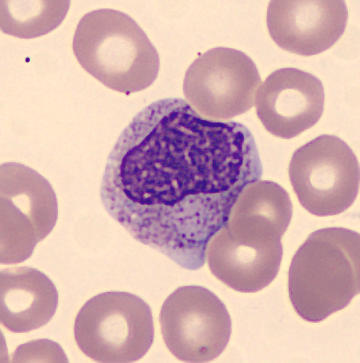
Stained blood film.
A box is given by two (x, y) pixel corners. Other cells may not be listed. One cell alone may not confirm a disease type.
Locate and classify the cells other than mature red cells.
Metamyelocyte: (98, 97)-(261, 270)